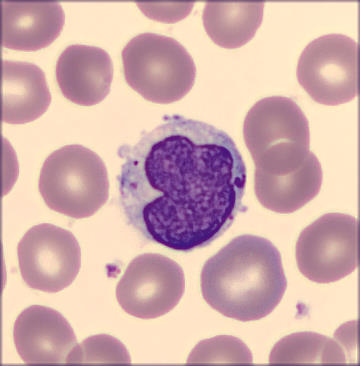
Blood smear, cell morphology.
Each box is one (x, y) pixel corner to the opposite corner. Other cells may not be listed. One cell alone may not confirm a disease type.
(117, 113) to (248, 252): large granular lymphocyte